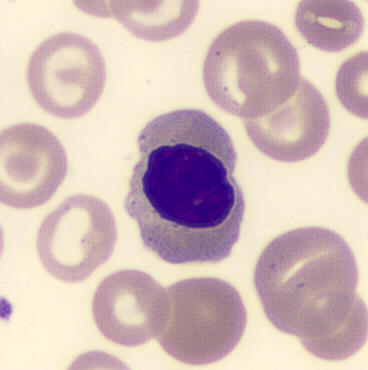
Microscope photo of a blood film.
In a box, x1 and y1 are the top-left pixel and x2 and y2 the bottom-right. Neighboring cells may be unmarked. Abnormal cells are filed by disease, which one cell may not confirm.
x1=124 y1=109 x2=248 y2=266: erythroblast